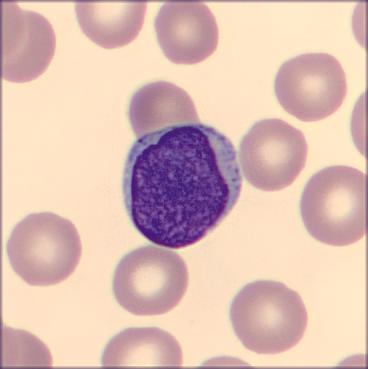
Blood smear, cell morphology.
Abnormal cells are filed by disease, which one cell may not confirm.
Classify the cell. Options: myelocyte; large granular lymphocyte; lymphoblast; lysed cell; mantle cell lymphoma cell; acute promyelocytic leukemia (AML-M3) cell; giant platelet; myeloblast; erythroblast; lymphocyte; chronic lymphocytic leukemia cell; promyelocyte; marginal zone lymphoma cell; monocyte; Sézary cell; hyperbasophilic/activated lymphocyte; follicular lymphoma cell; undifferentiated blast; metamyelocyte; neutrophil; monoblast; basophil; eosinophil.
Lymphocyte.